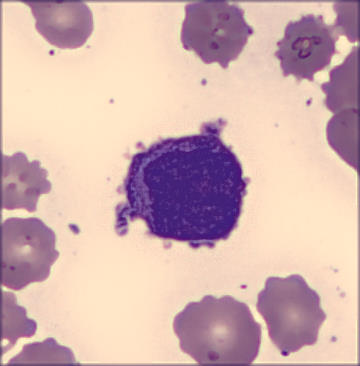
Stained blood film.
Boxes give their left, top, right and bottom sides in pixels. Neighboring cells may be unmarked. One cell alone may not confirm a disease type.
Acute promyelocytic leukemia (AML-M3) cell: left=120, top=128, right=250, bottom=248